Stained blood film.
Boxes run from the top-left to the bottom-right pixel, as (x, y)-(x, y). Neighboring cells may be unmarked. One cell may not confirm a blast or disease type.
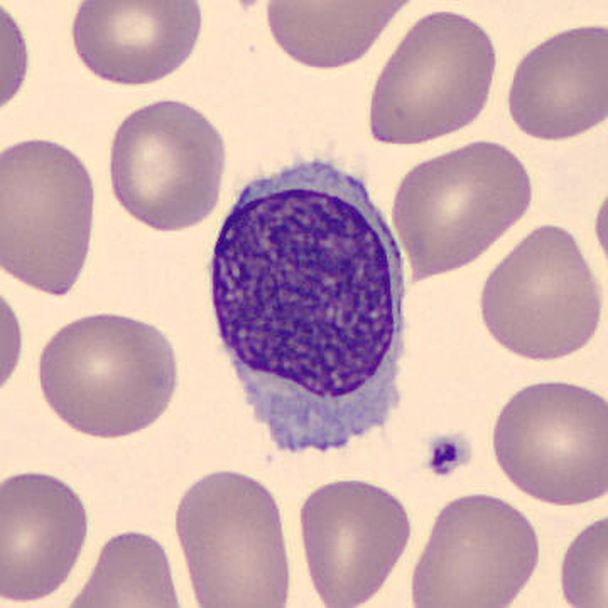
(207, 160)-(410, 454): marginal zone lymphoma cell